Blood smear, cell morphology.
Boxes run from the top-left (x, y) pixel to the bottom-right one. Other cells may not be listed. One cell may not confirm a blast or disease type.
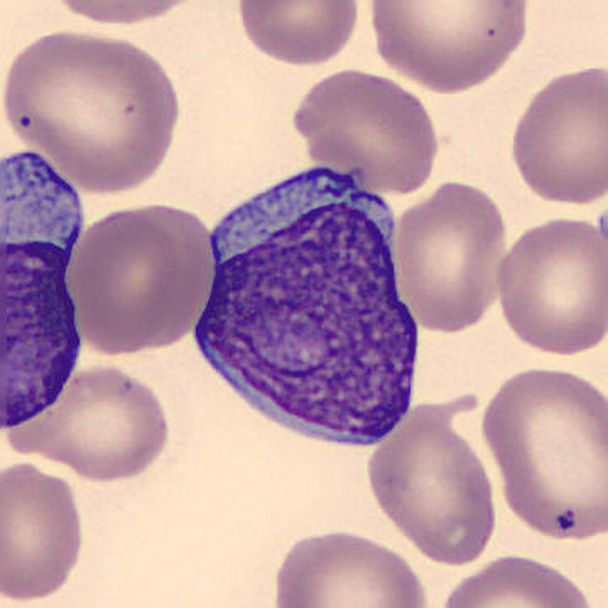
Myeloblast: (187, 167) to (424, 448)